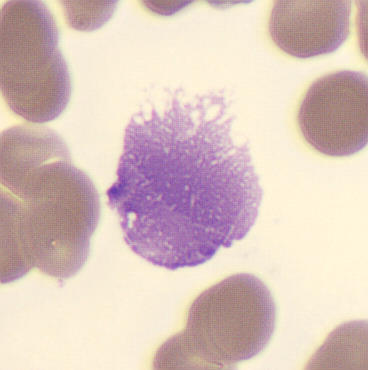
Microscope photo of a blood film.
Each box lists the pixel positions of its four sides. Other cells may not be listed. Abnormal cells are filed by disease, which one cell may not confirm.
Lysed cell: left=106, top=98, right=265, bottom=271